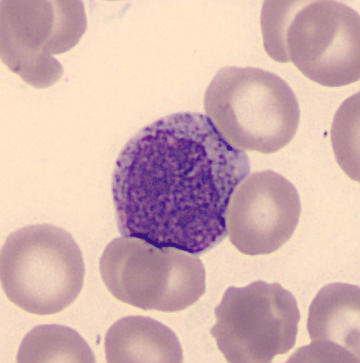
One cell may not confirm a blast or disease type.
Stained blood film.
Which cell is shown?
This is a myelocyte.